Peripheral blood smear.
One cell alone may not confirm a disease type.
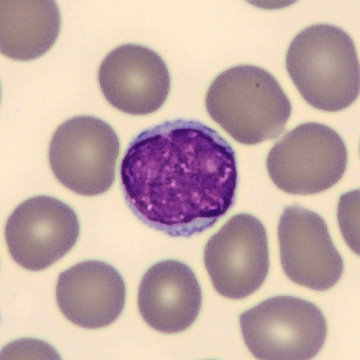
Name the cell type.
Follicular lymphoma cell.